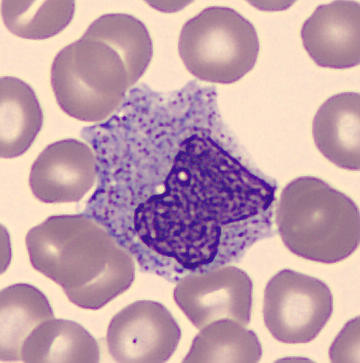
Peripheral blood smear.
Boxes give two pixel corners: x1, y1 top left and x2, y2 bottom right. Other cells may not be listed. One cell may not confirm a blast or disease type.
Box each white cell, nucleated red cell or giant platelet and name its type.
Metamyelocyte: x1=80 y1=75 x2=277 y2=284